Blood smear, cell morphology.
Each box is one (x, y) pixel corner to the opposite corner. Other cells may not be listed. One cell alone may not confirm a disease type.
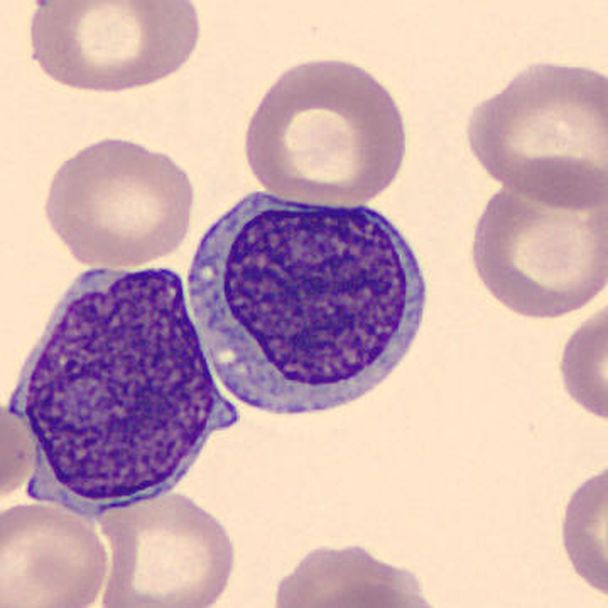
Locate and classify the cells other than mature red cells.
Myeloblast: (6, 261) to (227, 520)
Myeloblast: (187, 187) to (428, 417)